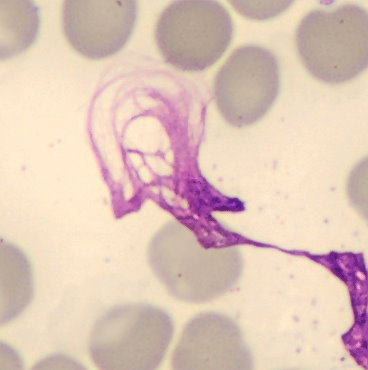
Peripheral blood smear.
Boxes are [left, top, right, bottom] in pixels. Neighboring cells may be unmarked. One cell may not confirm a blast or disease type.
Lysed cell: [86, 66, 209, 219]